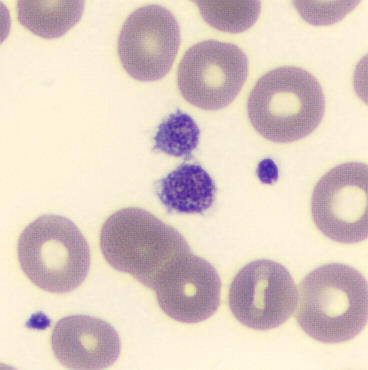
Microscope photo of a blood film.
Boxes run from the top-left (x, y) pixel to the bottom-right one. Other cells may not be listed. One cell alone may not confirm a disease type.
Giant platelet: (153, 161) to (218, 215)